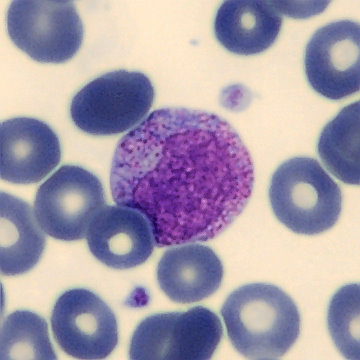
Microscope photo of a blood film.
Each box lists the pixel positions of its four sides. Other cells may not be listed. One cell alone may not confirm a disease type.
Promyelocyte: left=108, top=104, right=257, bottom=246